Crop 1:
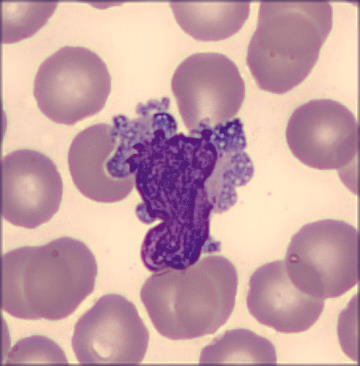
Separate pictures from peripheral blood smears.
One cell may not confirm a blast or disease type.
Hyperbasophilic/activated lymphocyte.
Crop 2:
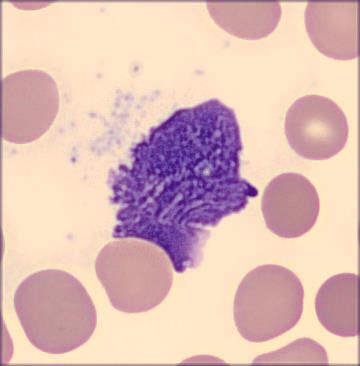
Lysed cell.